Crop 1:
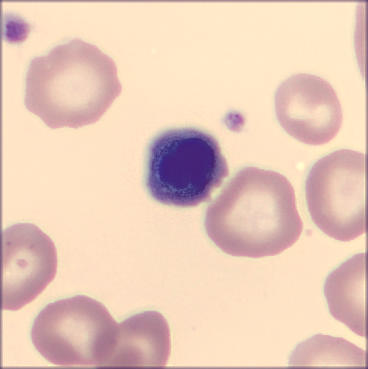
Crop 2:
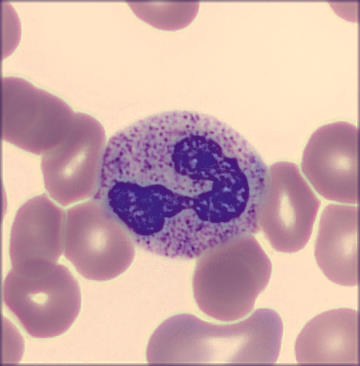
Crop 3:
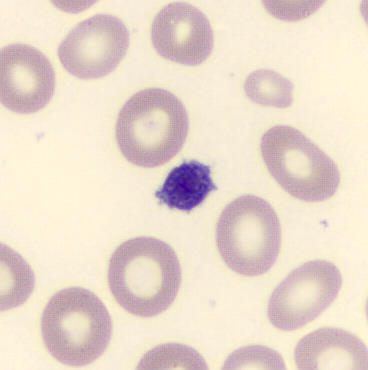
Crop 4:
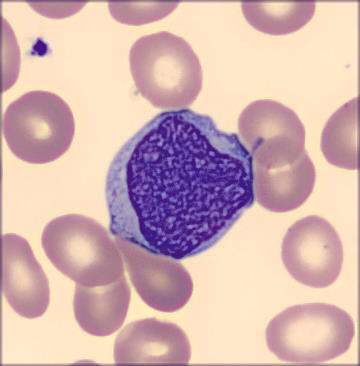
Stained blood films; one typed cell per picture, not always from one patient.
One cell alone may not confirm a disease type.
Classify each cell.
Crop 1: erythroblast
Crop 2: neutrophil
Crop 3: giant platelet
Crop 4: undifferentiated blast